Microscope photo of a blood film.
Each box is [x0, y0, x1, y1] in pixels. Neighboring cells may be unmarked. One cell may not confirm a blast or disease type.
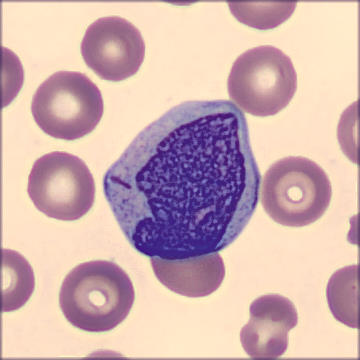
[103, 99, 259, 269]: acute promyelocytic leukemia (AML-M3) cell